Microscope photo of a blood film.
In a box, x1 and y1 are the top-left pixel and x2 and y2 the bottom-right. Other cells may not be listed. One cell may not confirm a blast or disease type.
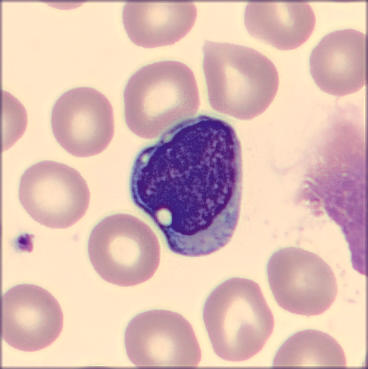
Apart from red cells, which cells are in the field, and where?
Chronic lymphocytic leukemia cell: x1=128 y1=113 x2=245 y2=258
Lysed cell: x1=299 y1=61 x2=368 y2=269